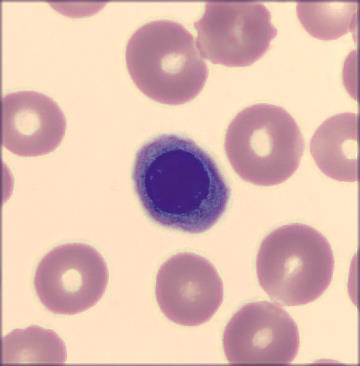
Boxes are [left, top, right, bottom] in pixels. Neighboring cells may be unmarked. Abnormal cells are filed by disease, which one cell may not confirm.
Stained blood film.
[131, 133, 229, 235]: erythroblast